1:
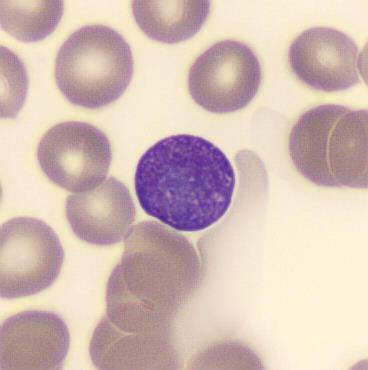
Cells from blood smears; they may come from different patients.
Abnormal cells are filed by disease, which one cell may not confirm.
Undifferentiated blast.
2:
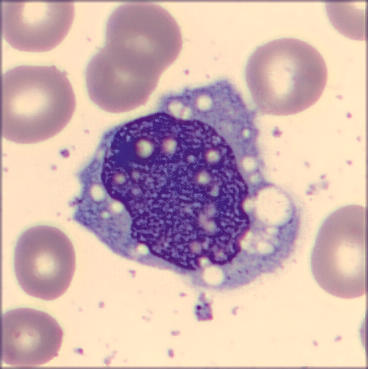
Monoblast.